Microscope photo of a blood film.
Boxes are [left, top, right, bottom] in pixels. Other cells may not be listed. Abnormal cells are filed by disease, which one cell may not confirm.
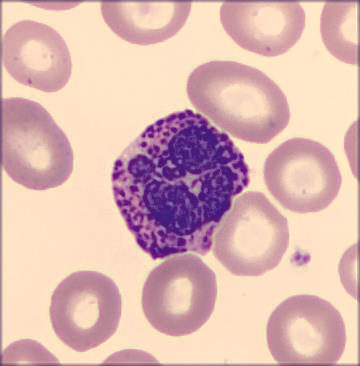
Basophil: [108, 109, 247, 260]